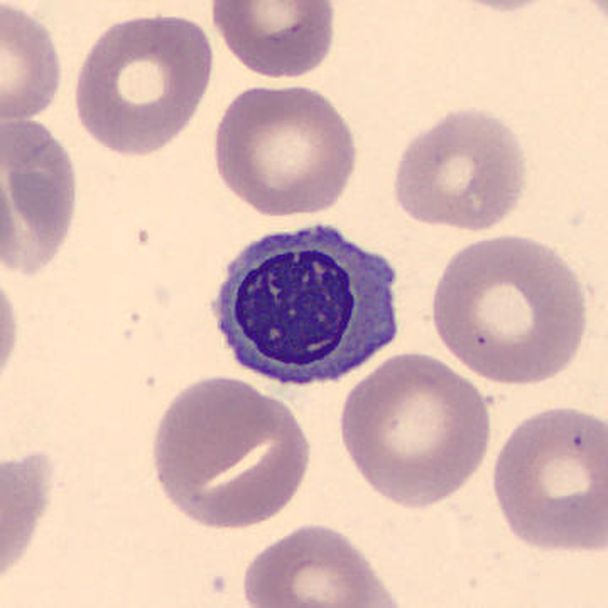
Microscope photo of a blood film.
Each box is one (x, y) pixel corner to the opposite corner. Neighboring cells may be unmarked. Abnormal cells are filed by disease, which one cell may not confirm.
Erythroblast: (214, 220) to (398, 386)